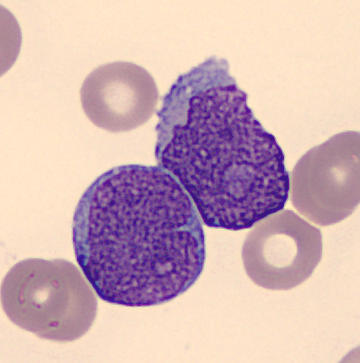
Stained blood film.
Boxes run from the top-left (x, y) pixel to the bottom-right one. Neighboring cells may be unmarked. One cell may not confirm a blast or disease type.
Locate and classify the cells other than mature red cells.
Myeloblast: (68, 162) to (207, 308)
Myeloblast: (150, 55) to (289, 233)